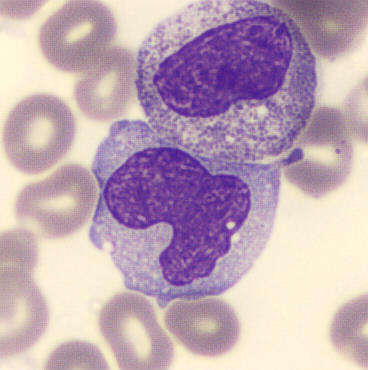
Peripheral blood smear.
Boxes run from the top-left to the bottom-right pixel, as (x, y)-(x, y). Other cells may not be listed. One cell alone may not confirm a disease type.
Monocyte: (89, 121)-(275, 302)